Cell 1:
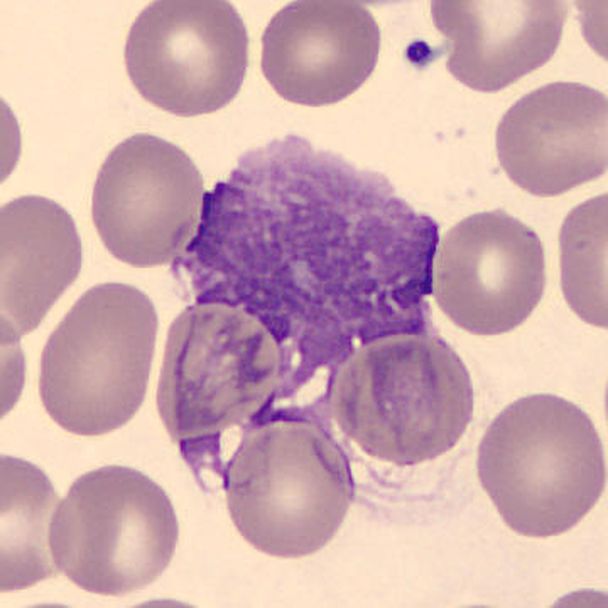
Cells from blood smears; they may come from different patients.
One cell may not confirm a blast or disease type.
Lysed cell.
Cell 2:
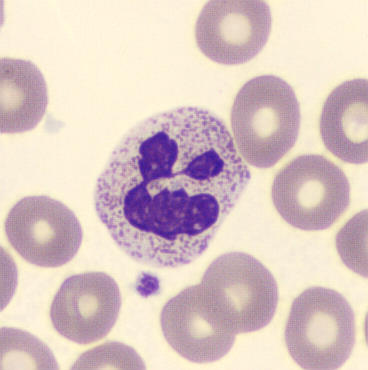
Neutrophil.